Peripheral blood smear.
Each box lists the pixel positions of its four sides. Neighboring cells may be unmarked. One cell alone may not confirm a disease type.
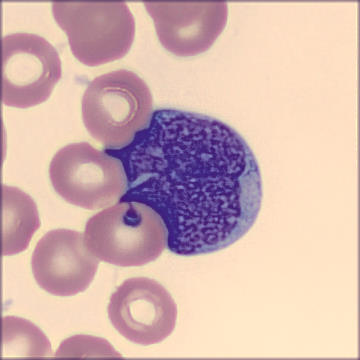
Undifferentiated blast: left=106, top=104, right=265, bottom=255